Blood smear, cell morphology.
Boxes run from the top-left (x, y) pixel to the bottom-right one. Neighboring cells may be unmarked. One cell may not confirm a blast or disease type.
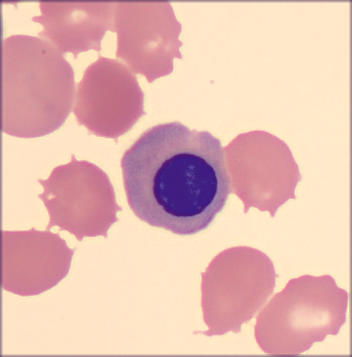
(122, 120) to (230, 234): erythroblast